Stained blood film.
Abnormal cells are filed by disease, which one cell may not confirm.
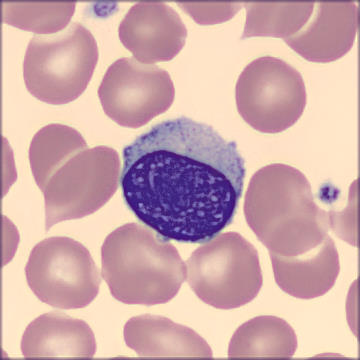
The cell is a large granular lymphocyte.